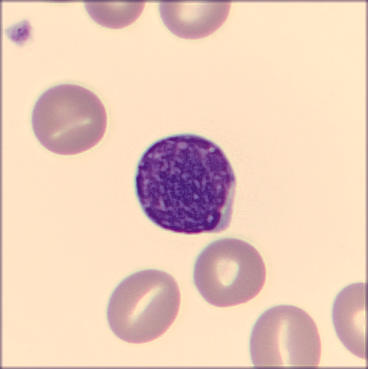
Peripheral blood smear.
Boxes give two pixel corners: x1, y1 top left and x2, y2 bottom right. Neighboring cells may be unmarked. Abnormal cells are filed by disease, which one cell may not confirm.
x1=132 y1=131 x2=237 y2=235: lymphoblast